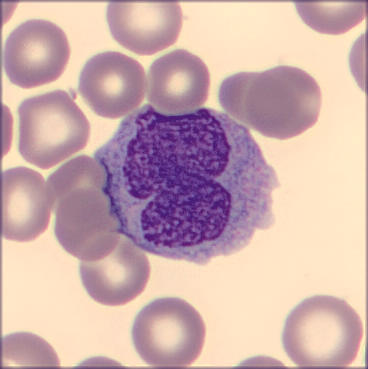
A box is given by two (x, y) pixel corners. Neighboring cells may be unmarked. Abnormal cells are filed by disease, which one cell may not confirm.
Blood smear, cell morphology.
Monocyte: (94, 100)-(277, 265)